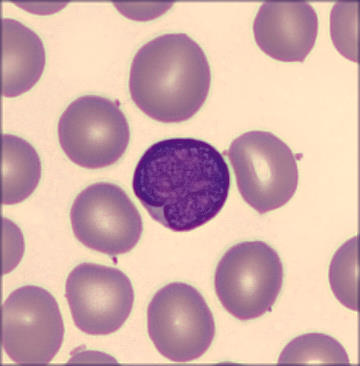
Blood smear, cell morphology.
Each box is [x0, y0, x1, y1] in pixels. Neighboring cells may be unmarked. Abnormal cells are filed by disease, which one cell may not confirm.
Follicular lymphoma cell: [131, 134, 231, 233]